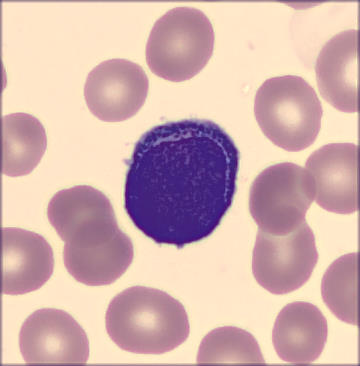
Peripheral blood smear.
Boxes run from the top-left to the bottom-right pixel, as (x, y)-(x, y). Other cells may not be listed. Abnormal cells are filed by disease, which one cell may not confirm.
Acute promyelocytic leukemia (AML-M3) cell: (122, 116)-(241, 246)